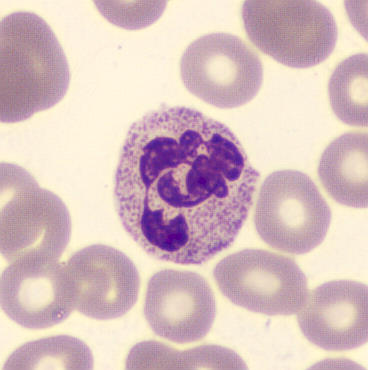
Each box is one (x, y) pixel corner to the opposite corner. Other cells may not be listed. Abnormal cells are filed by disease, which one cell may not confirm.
Blood smear, cell morphology.
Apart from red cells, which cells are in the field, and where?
Neutrophil: (112, 104) to (259, 268)